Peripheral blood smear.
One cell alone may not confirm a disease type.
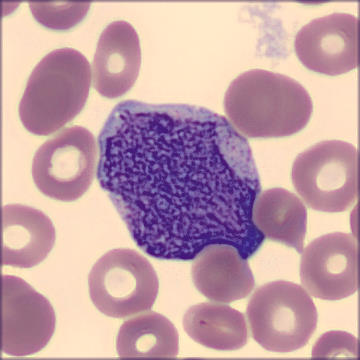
Acute promyelocytic leukemia (AML-M3) cell.